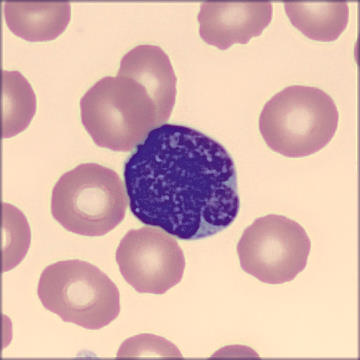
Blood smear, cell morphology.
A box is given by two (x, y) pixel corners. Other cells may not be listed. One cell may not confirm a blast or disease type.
(122, 121)-(241, 242): undifferentiated blast